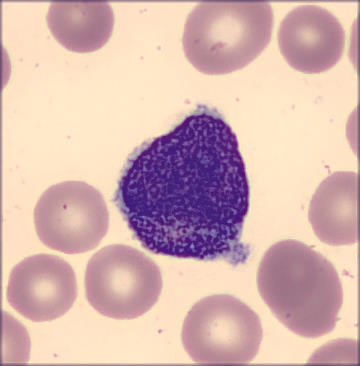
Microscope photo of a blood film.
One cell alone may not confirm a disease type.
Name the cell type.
Acute promyelocytic leukemia (AML-M3) cell.